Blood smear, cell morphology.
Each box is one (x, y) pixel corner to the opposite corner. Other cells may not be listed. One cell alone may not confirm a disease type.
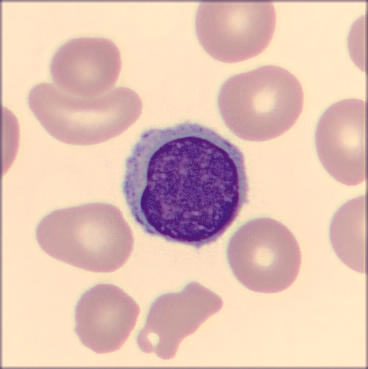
(122, 118) to (249, 248): lymphocyte